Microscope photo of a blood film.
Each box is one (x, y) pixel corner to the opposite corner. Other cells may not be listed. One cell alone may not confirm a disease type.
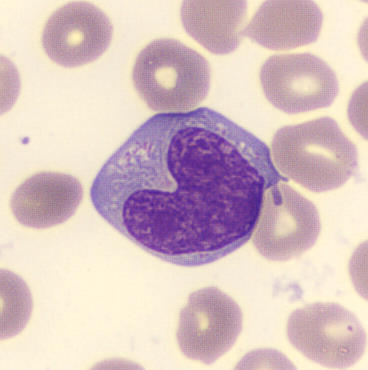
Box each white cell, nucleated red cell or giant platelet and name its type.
Hyperbasophilic/activated lymphocyte: (88, 105) to (275, 270)